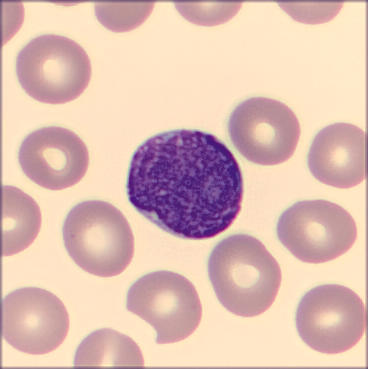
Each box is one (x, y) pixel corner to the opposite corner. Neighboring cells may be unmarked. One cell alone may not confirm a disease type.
Blood smear, cell morphology.
(125, 126) to (244, 240): lymphoblast